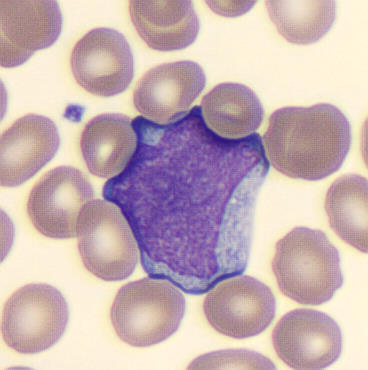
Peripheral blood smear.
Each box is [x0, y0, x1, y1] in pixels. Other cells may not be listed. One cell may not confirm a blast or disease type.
[100, 105, 275, 295]: myeloblast